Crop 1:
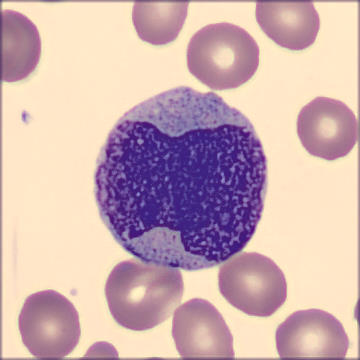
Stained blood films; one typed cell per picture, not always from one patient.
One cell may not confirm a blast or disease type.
Acute promyelocytic leukemia (AML-M3) cell.
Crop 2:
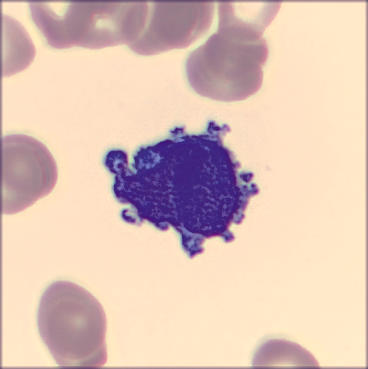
Acute promyelocytic leukemia (AML-M3) cell.
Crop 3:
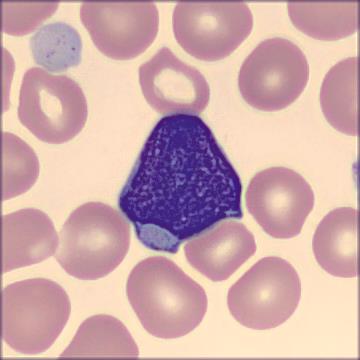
Undifferentiated blast.
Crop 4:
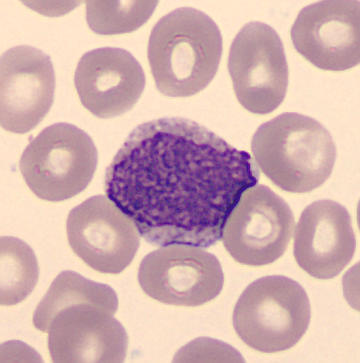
Myelocyte.